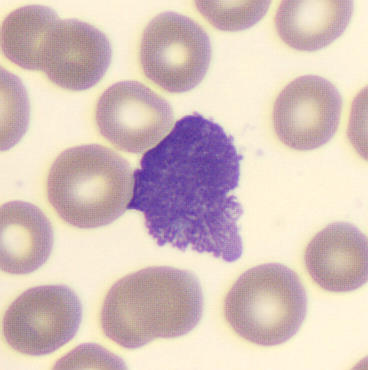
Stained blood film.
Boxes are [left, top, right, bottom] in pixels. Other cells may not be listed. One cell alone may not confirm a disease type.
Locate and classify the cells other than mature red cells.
Lysed cell: [126, 110, 246, 261]